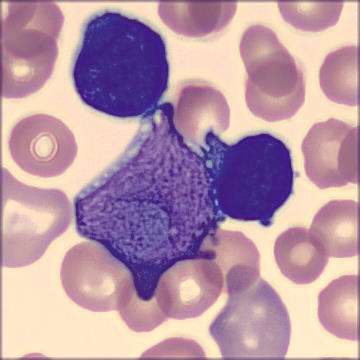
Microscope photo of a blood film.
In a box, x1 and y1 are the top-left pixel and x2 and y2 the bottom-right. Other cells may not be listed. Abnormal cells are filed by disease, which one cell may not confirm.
Lymphocyte: x1=48 y1=12 x2=185 y2=111
Lymphoblast: x1=72 y1=106 x2=225 y2=299
Lymphocyte: x1=216 y1=142 x2=289 y2=227
3 cells are marked: lymphocyte (2) and lymphoblast (1).